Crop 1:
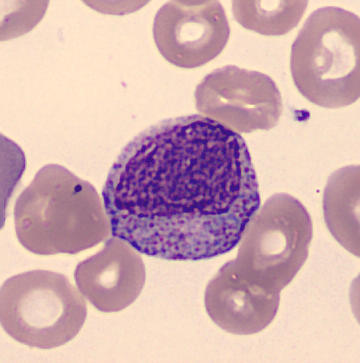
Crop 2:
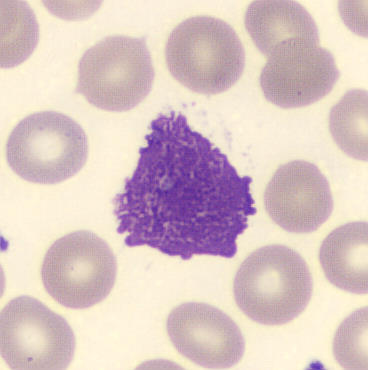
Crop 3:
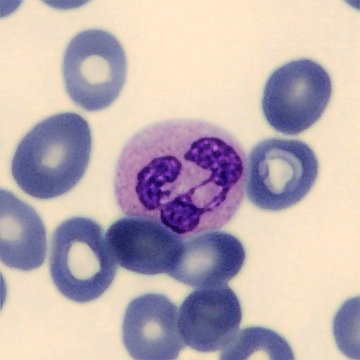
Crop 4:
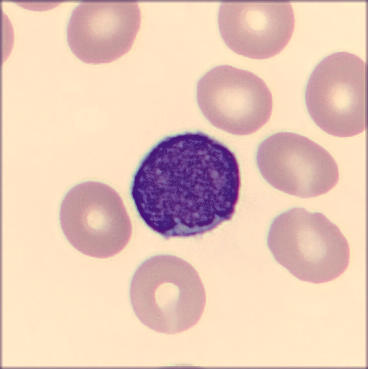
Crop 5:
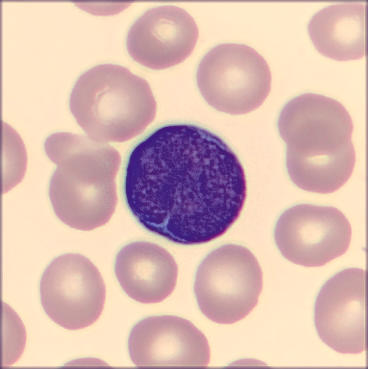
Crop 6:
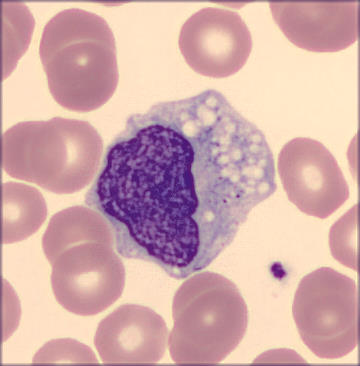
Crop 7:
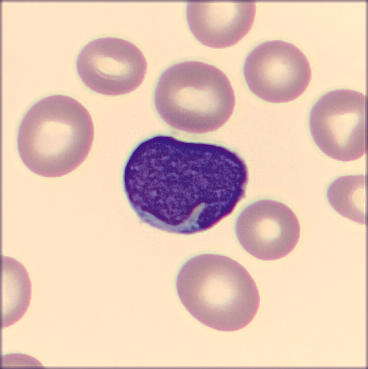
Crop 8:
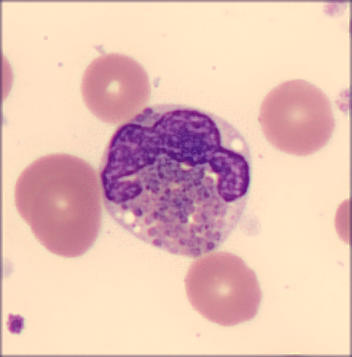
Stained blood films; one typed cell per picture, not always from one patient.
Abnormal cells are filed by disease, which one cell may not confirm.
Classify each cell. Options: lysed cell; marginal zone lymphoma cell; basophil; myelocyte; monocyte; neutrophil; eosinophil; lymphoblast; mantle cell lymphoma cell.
Crop 1: myelocyte
Crop 2: lysed cell
Crop 3: neutrophil
Crop 4: lymphoblast
Crop 5: lymphoblast
Crop 6: monocyte
Crop 7: lymphoblast
Crop 8: eosinophil